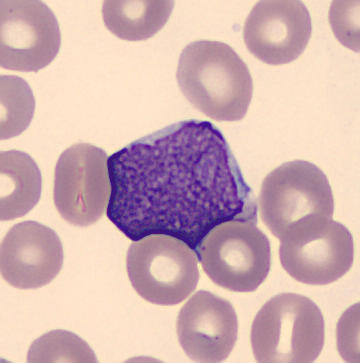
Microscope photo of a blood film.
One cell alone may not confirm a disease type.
Undifferentiated blast.